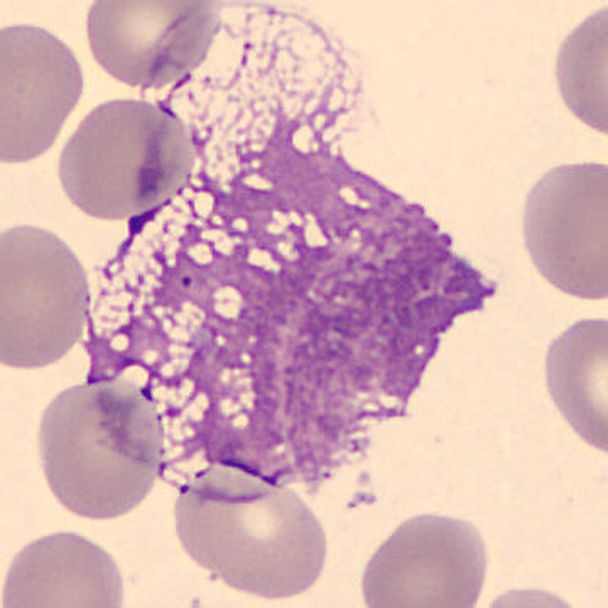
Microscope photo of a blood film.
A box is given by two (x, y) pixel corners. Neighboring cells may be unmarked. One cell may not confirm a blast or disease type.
(90, 20)-(487, 527): lysed cell